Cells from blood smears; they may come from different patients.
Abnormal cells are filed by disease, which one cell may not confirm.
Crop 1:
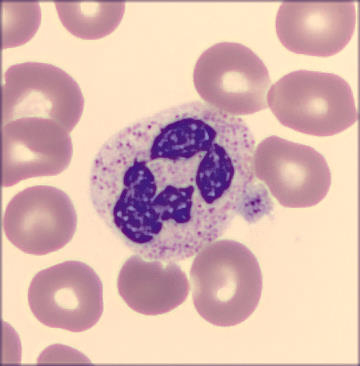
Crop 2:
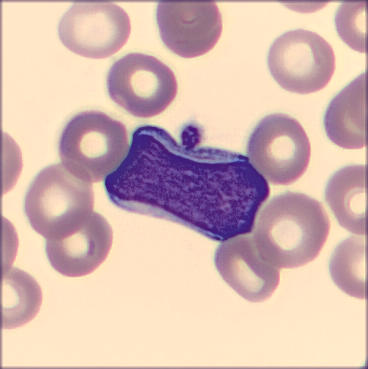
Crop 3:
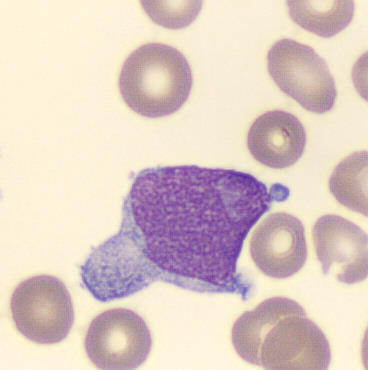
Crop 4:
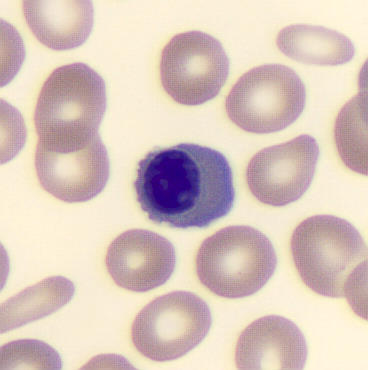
Crop 1: neutrophil
Crop 2: undifferentiated blast
Crop 3: undifferentiated blast
Crop 4: erythroblast